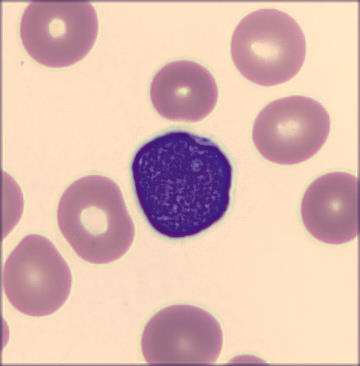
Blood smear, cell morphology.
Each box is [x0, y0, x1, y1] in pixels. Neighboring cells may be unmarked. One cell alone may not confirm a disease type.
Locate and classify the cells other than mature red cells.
Lymphoblast: [128, 127, 234, 239]